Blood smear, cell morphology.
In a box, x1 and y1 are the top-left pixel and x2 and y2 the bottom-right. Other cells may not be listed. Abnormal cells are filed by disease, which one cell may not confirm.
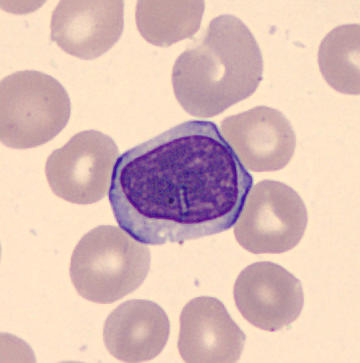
x1=106 y1=118 x2=251 y2=246: hyperbasophilic/activated lymphocyte